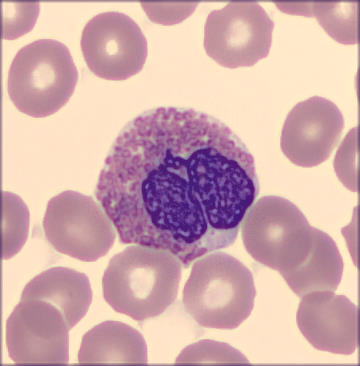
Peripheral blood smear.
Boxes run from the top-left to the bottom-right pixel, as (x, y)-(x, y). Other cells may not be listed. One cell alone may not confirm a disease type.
(94, 103)-(258, 269): eosinophil